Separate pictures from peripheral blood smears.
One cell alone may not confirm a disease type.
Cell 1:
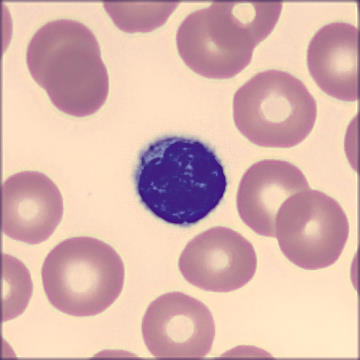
Chronic lymphocytic leukemia cell.
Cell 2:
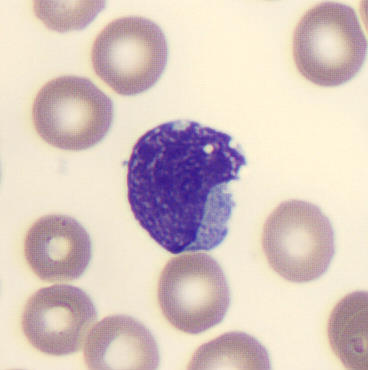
Lymphoblast.
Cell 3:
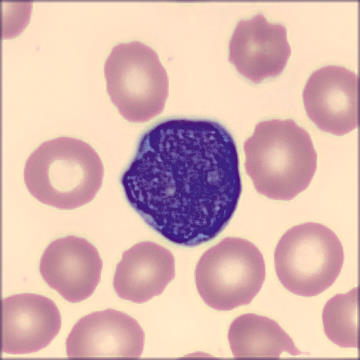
Undifferentiated blast.
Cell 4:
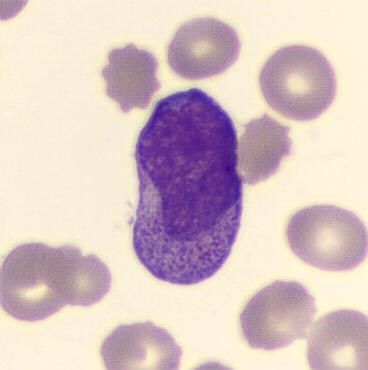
Acute promyelocytic leukemia (AML-M3) cell.